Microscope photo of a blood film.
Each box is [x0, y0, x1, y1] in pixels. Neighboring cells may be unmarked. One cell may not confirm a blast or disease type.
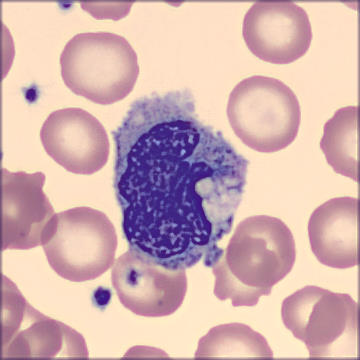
[109, 92, 249, 271]: monocyte